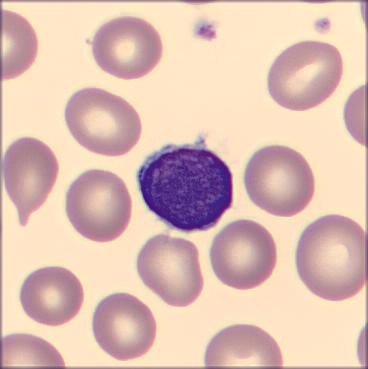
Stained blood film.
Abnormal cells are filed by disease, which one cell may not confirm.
This is a follicular lymphoma cell.